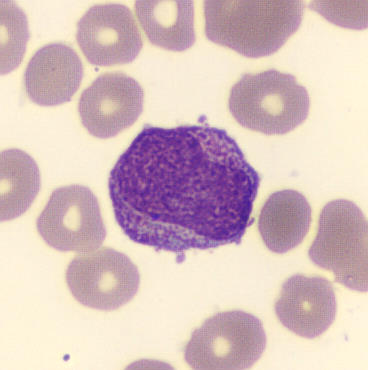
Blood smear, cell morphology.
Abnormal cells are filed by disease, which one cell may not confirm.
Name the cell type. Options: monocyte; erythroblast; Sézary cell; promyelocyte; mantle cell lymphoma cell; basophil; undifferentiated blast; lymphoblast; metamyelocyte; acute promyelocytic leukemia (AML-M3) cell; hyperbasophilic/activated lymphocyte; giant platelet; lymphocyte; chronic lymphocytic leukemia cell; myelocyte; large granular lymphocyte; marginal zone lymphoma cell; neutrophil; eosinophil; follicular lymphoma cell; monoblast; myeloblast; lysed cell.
The cell is an acute promyelocytic leukemia (AML-M3) cell.